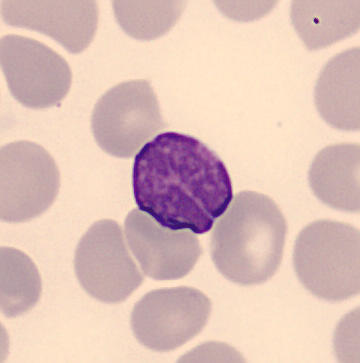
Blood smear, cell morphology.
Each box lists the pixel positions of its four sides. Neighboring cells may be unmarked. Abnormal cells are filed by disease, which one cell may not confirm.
Follicular lymphoma cell: left=127, top=130, right=233, bottom=252